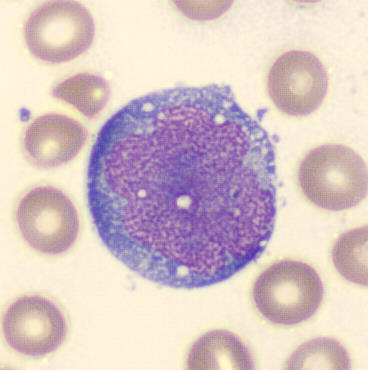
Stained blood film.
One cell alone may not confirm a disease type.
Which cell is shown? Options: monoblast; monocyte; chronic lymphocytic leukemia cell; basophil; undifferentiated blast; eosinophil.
The cell is a monoblast.